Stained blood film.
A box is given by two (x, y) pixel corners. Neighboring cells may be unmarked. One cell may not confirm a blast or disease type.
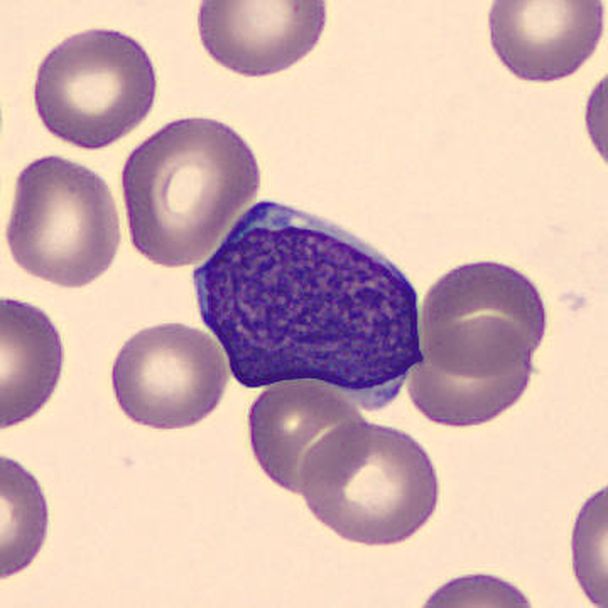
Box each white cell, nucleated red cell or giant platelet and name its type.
Myeloblast: (192, 196)-(422, 408)